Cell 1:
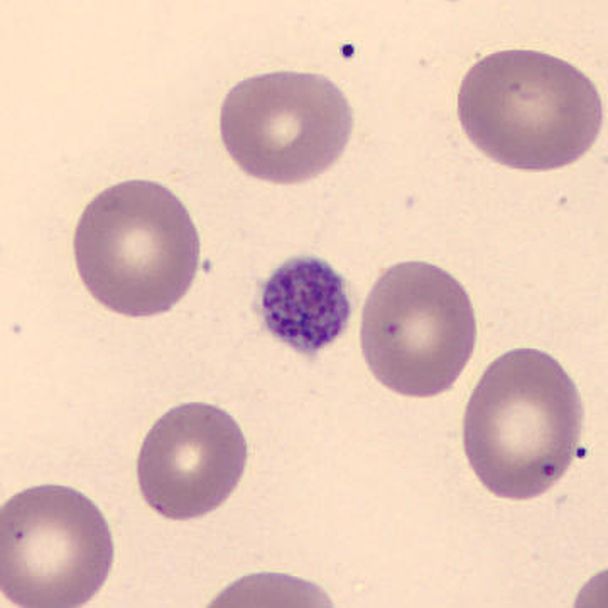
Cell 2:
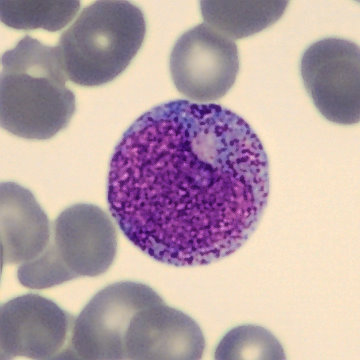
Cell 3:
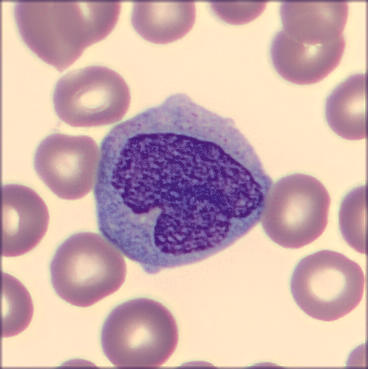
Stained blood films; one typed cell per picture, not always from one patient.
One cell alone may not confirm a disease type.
Cell 1: giant platelet
Cell 2: promyelocyte
Cell 3: monocyte